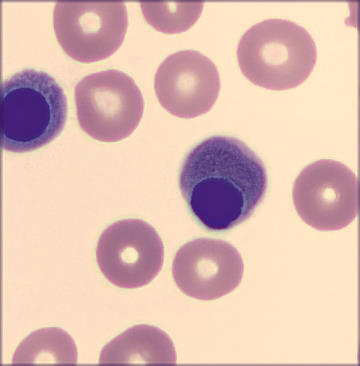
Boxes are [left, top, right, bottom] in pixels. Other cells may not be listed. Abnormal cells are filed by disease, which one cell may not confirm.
Peripheral blood smear.
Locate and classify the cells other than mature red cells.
Erythroblast: [0, 69, 70, 154]
Erythroblast: [178, 133, 268, 231]